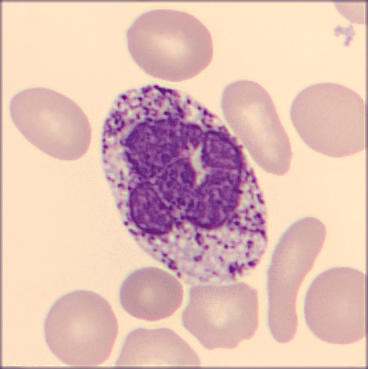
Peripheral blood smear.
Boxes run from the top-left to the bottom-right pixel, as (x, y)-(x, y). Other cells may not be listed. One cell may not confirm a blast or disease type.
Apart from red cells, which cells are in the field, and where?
Basophil: (96, 80)-(265, 286)